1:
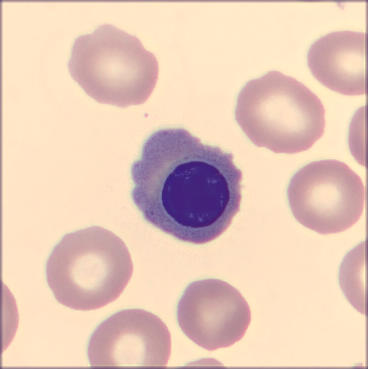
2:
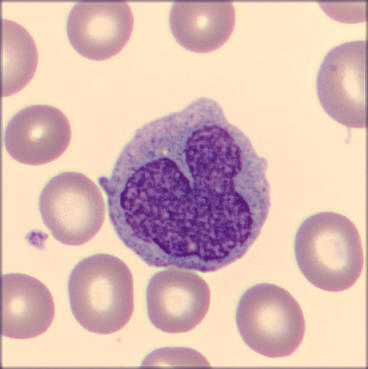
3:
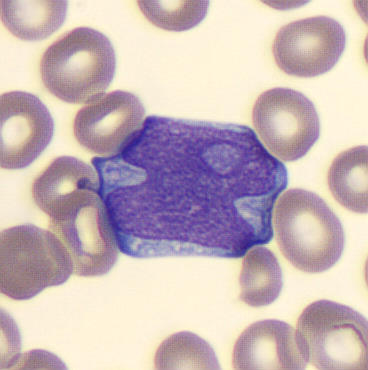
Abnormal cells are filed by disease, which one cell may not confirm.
Separate pictures from peripheral blood smears.
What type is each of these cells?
1: erythroblast
2: monocyte
3: myeloblast